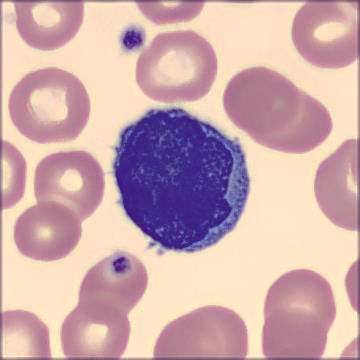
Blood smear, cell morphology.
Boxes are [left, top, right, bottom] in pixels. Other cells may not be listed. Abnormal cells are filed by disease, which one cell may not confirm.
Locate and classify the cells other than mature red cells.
Sézary cell: [111, 104, 251, 253]